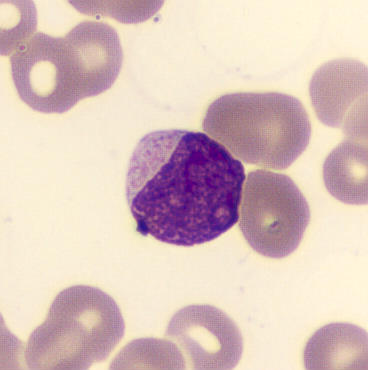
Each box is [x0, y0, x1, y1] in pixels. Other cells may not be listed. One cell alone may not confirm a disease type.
Peripheral blood smear.
Myeloblast: [124, 126, 246, 248]